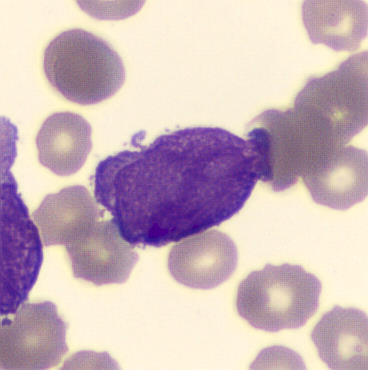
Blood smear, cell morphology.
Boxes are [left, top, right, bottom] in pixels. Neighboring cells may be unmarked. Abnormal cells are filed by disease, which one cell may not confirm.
Acute promyelocytic leukemia (AML-M3) cell: [91, 123, 263, 250]